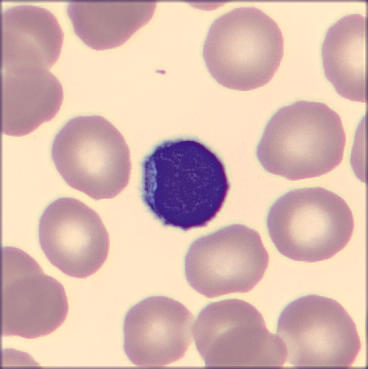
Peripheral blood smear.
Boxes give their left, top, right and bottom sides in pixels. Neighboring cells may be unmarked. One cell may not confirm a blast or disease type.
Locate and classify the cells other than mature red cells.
Lymphocyte: left=138, top=135, right=229, bottom=231